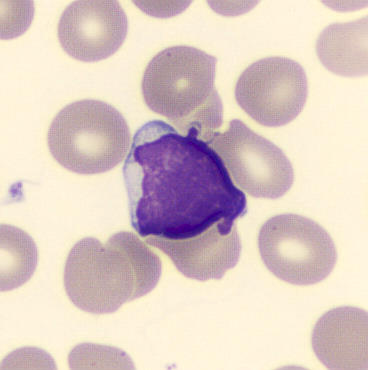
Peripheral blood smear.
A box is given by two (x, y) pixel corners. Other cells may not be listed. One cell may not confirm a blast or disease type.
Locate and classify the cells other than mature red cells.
Chronic lymphocytic leukemia cell: (123, 117)-(246, 277)